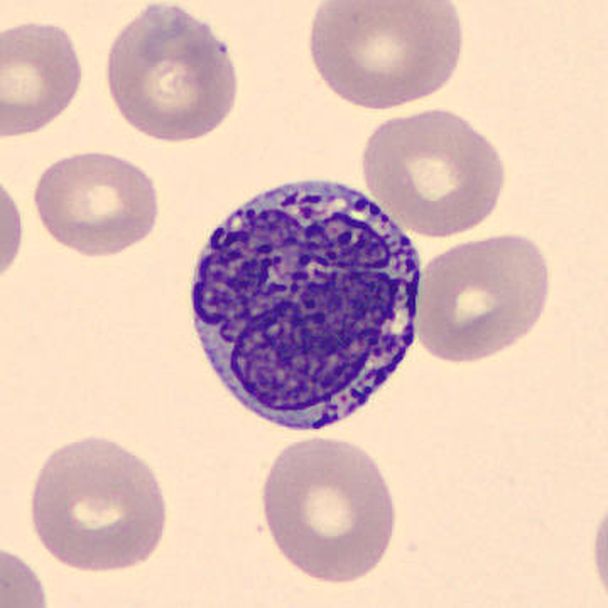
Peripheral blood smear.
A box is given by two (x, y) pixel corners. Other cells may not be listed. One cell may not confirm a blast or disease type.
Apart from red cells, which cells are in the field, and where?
Basophil: (190, 174)-(422, 430)